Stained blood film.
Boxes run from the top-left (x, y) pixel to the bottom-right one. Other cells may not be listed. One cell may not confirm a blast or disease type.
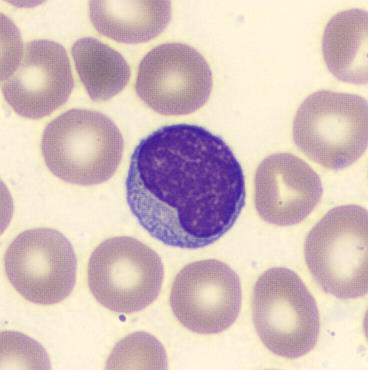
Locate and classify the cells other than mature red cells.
Lymphocyte: (123, 120) to (249, 251)